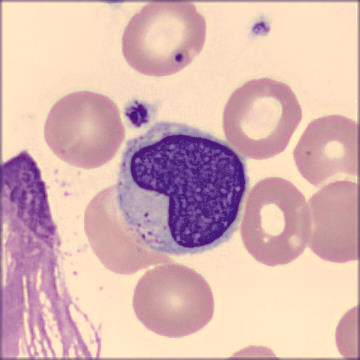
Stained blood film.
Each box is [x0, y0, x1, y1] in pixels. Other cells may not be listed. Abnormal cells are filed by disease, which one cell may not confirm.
[116, 119, 248, 256]: large granular lymphocyte